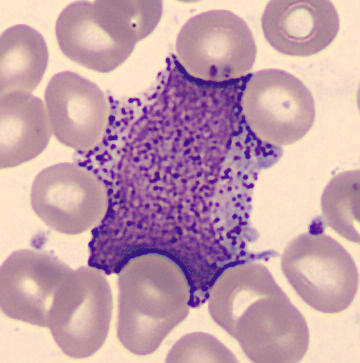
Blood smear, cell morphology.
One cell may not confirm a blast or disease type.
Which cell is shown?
Promyelocyte.